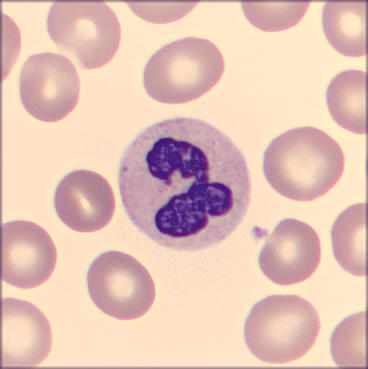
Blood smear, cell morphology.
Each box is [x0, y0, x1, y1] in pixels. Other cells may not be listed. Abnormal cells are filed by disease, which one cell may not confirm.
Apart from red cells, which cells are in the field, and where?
Neutrophil: [117, 114, 250, 254]